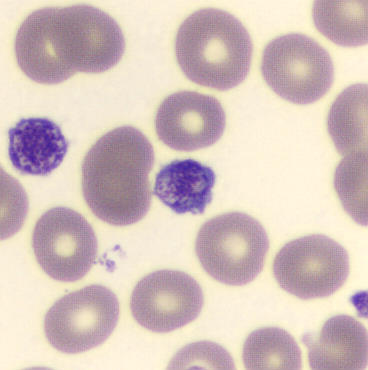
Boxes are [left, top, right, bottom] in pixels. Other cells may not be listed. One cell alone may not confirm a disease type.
Peripheral blood smear.
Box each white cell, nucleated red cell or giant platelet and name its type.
Giant platelet: [154, 158, 220, 216]